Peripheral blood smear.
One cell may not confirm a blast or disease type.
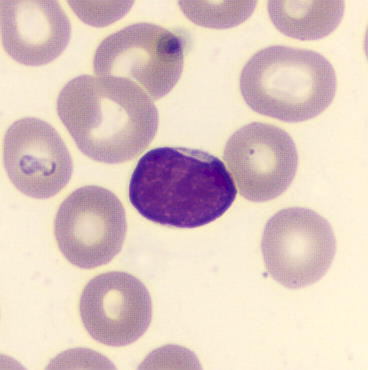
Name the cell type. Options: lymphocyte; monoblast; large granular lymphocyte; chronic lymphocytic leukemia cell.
This is a lymphocyte.